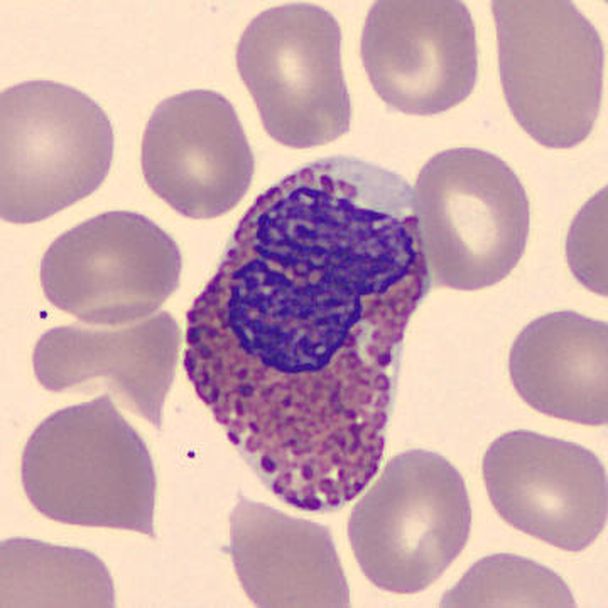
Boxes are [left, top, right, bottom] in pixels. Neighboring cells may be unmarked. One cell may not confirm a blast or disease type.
Blood smear, cell morphology.
[182, 153, 434, 514]: eosinophil